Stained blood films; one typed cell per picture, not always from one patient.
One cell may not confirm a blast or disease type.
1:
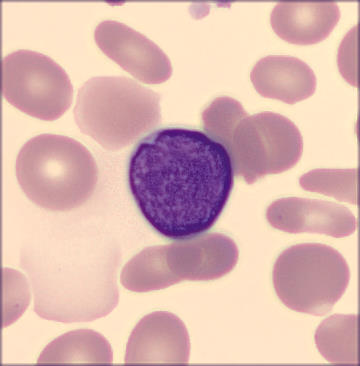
Lymphoblast.
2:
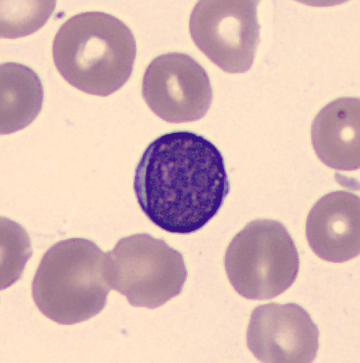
Chronic lymphocytic leukemia cell.